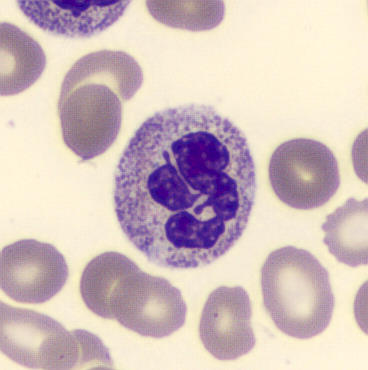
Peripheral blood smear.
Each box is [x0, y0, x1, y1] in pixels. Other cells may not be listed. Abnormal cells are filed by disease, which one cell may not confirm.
[111, 102, 260, 271]: neutrophil